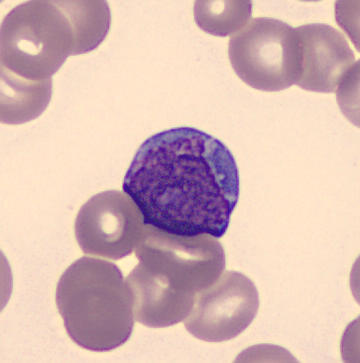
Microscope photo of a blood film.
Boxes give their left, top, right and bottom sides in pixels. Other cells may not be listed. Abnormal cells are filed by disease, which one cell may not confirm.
left=122, top=123, right=242, bottom=242: lymphoblast